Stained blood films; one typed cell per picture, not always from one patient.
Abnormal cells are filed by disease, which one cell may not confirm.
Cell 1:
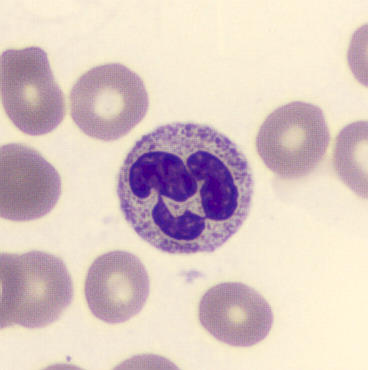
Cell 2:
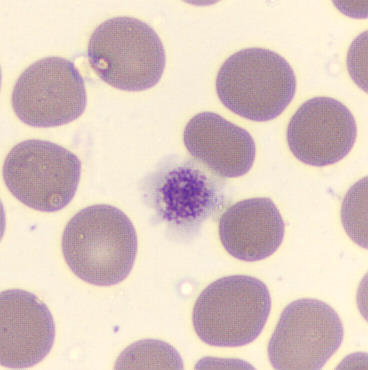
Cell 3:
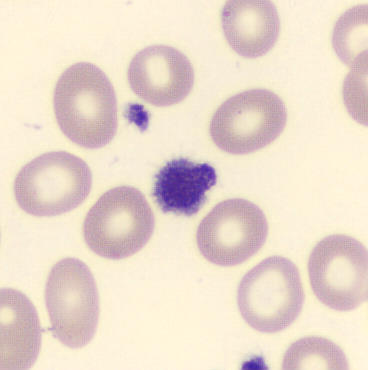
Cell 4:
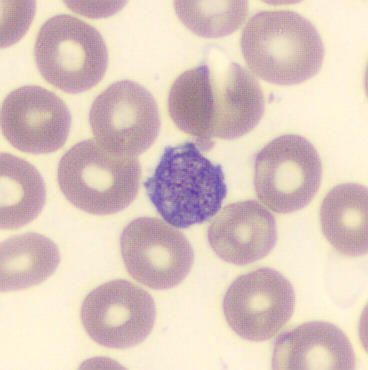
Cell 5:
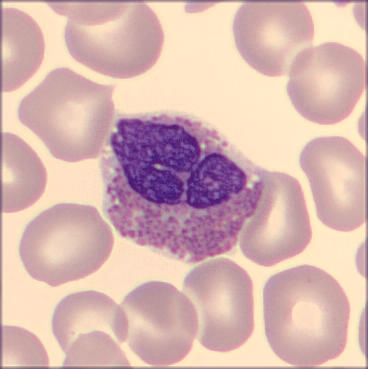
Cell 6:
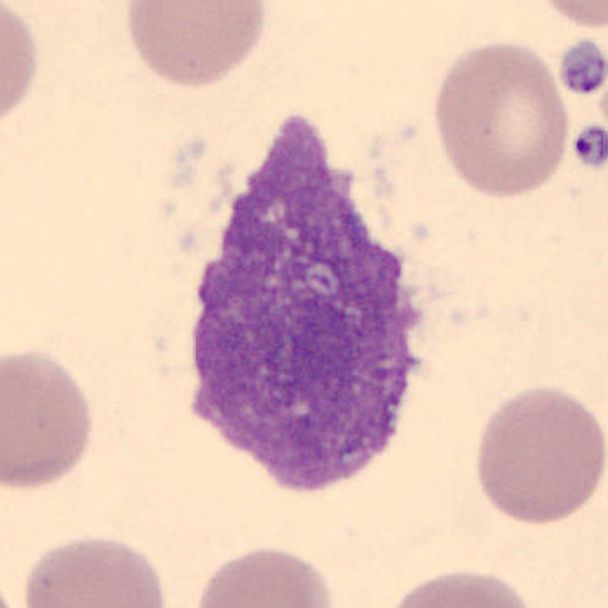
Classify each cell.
Cell 1: neutrophil
Cell 2: giant platelet
Cell 3: giant platelet
Cell 4: giant platelet
Cell 5: eosinophil
Cell 6: lysed cell